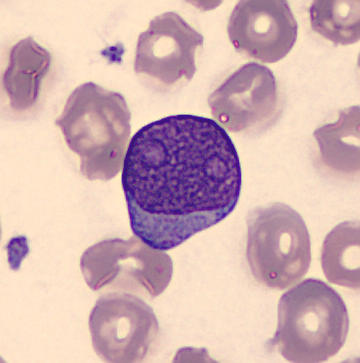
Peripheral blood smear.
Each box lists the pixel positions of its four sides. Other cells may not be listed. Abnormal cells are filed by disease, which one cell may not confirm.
left=119, top=113, right=244, bottom=251: myeloblast